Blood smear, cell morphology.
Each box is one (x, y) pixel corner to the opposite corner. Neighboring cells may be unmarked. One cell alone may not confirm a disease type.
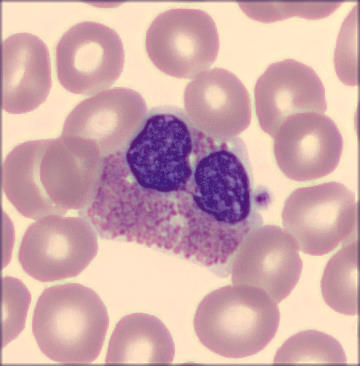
(86, 106) to (255, 269): eosinophil